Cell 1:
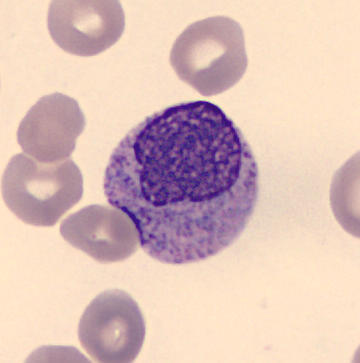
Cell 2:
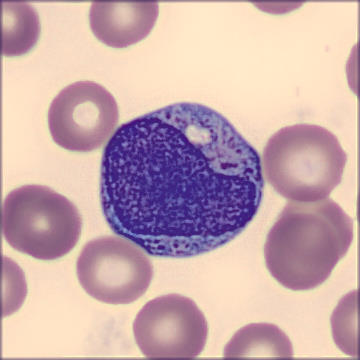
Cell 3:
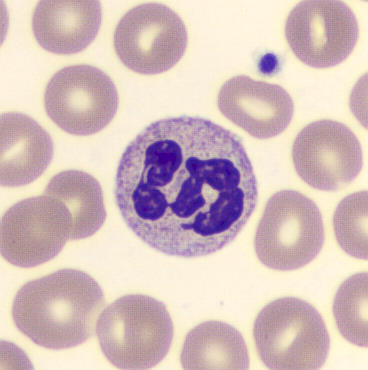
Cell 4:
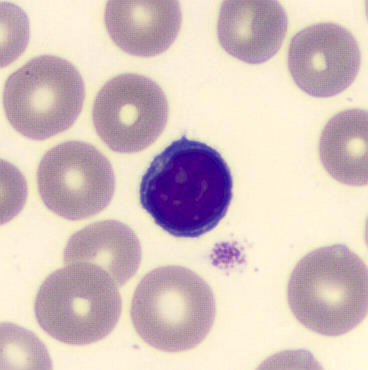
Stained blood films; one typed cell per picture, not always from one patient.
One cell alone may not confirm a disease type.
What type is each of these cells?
Cell 1: myelocyte
Cell 2: acute promyelocytic leukemia (AML-M3) cell
Cell 3: neutrophil
Cell 4: lymphocyte